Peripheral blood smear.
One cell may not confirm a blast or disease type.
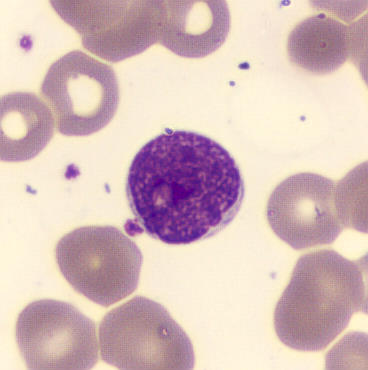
Cell type: myeloblast.